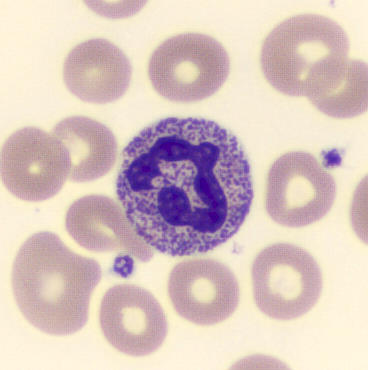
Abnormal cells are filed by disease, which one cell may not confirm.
Peripheral blood smear.
The cell is a neutrophil.